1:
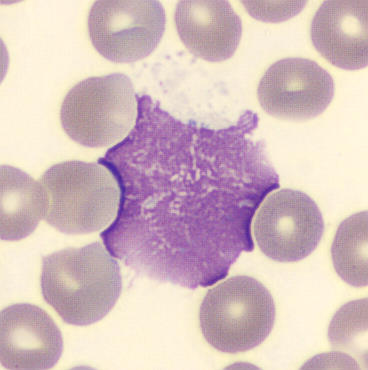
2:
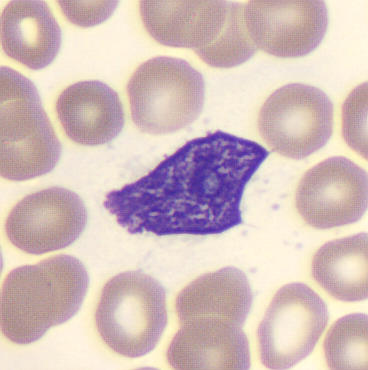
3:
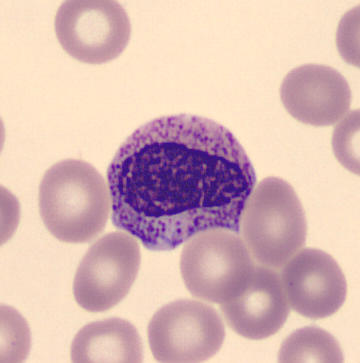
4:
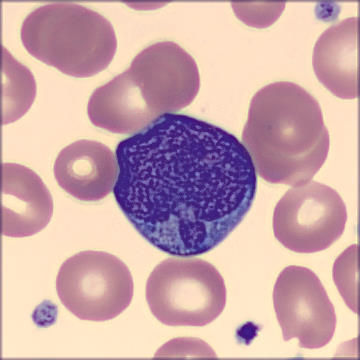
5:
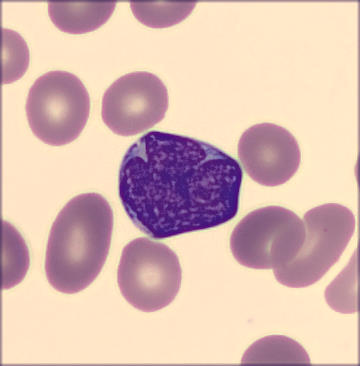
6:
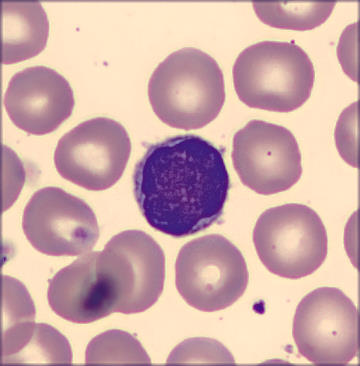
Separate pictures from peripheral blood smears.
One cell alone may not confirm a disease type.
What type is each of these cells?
1: lysed cell
2: lysed cell
3: myelocyte
4: myeloblast
5: follicular lymphoma cell
6: large granular lymphocyte